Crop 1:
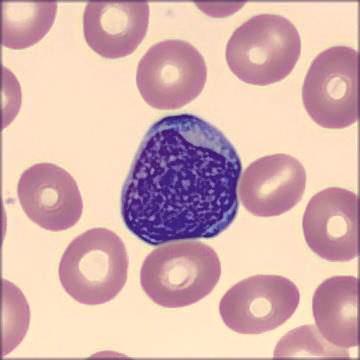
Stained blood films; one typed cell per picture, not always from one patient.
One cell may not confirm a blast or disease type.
Undifferentiated blast.
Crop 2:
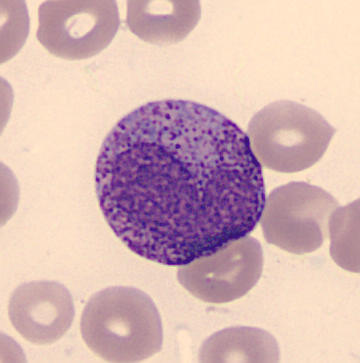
Promyelocyte.